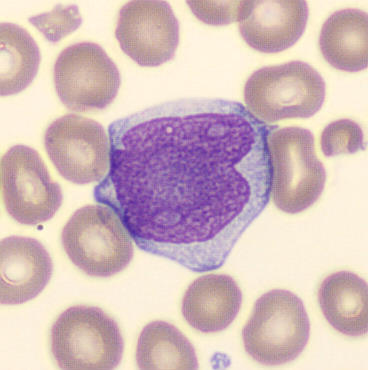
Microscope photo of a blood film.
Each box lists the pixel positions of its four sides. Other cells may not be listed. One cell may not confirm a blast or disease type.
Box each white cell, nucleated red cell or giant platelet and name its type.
Monoblast: left=94, top=92, right=279, bottom=276